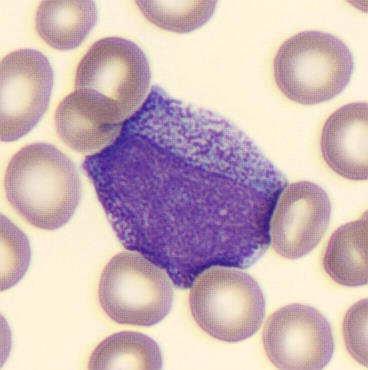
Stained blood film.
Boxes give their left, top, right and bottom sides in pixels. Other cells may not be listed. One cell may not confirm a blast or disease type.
Promyelocyte: left=80, top=84, right=290, bottom=289